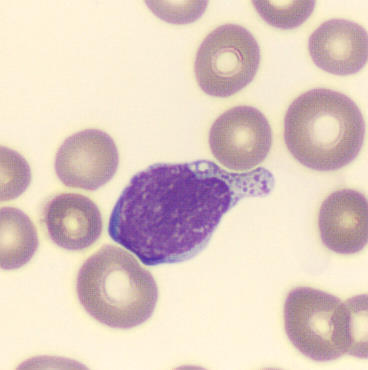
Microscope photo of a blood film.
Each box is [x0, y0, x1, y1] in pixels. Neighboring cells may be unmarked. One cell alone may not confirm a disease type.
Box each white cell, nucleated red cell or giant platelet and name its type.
Large granular lymphocyte: [105, 155, 256, 268]